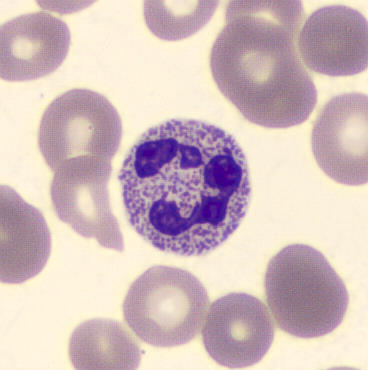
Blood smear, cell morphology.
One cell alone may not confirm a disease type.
The cell is a neutrophil.